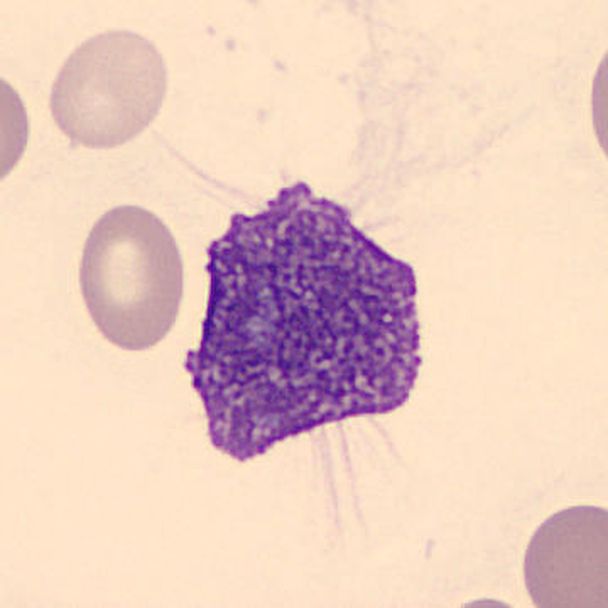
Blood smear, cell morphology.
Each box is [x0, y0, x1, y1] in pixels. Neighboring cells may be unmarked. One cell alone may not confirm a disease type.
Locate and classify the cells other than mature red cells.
Lysed cell: [182, 180, 422, 460]